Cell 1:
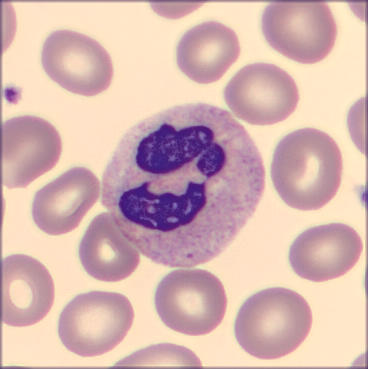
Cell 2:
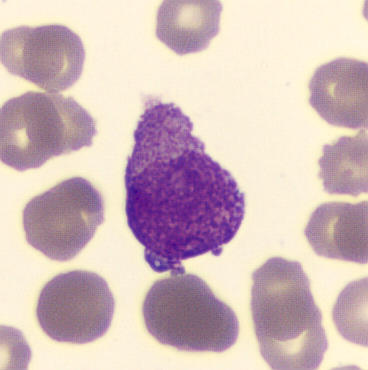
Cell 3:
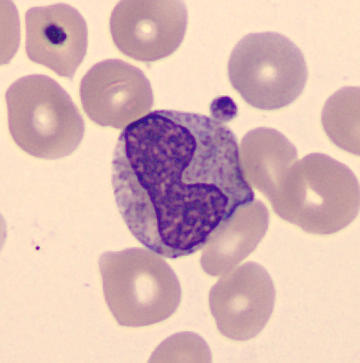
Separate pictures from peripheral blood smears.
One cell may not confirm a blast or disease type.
Cell 1: neutrophil
Cell 2: acute promyelocytic leukemia (AML-M3) cell
Cell 3: metamyelocyte